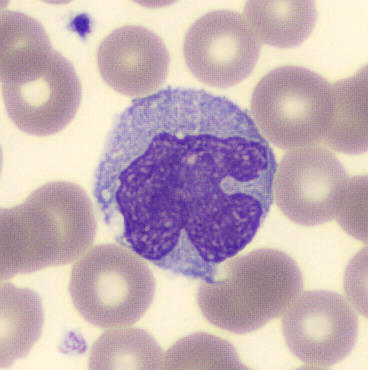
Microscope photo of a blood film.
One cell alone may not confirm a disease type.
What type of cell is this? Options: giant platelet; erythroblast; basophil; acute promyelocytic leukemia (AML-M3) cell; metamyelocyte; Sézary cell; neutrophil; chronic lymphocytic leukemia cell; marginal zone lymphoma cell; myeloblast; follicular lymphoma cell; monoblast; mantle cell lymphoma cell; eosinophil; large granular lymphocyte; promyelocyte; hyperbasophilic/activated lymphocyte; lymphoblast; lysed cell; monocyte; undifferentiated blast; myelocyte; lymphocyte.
The cell is a monocyte.